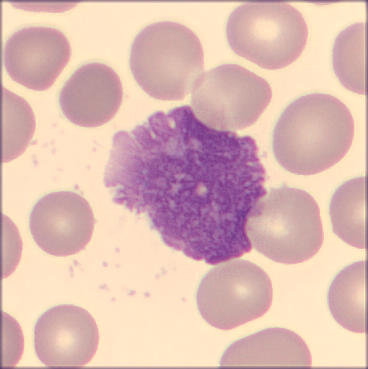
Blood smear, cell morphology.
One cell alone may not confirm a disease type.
Cell type: lysed cell.